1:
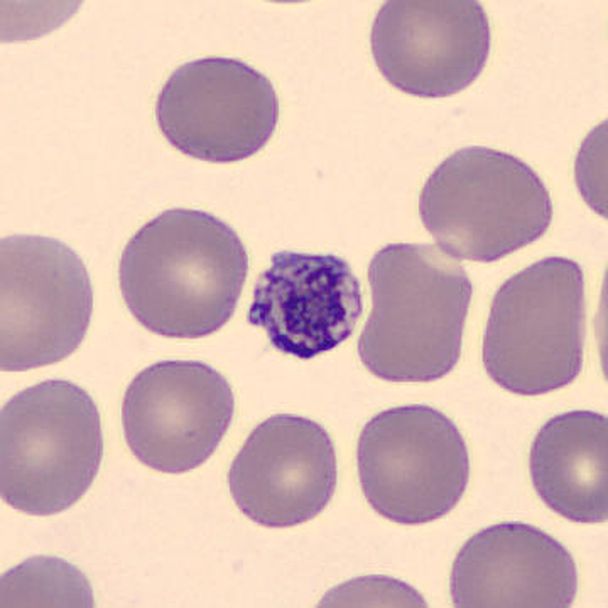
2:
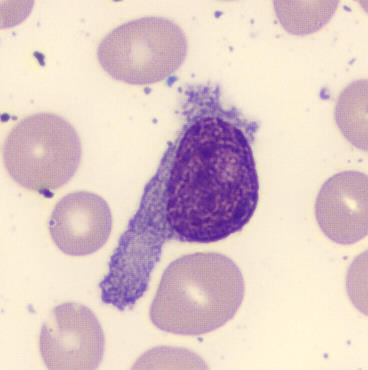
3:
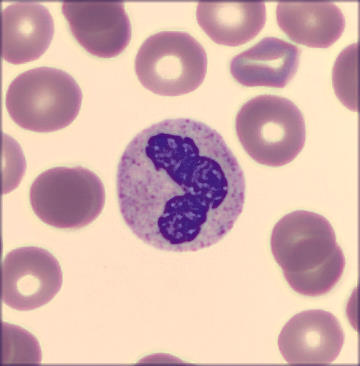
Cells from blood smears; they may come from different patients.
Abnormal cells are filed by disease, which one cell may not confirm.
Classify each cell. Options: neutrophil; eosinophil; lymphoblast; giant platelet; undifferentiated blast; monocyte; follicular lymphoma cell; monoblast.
1: giant platelet
2: lymphoblast
3: neutrophil